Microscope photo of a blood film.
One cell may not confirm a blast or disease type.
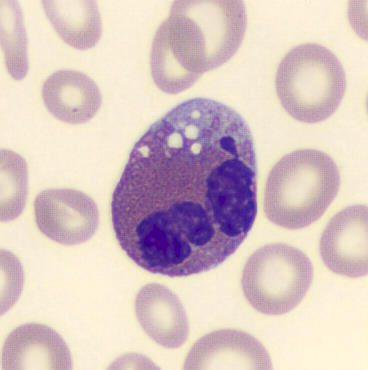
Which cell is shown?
Eosinophil.